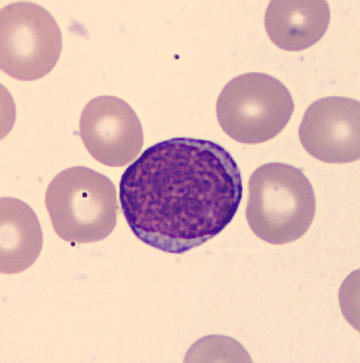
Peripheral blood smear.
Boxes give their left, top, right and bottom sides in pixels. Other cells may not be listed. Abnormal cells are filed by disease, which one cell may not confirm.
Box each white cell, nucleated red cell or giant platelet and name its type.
Lymphoblast: left=119, top=133, right=242, bottom=255